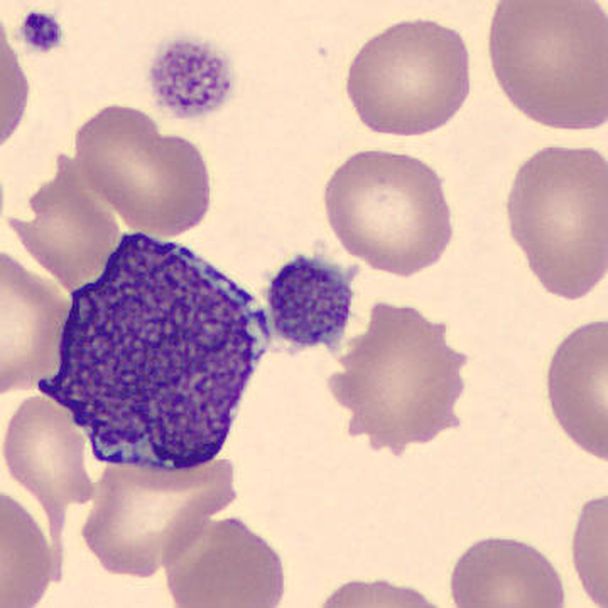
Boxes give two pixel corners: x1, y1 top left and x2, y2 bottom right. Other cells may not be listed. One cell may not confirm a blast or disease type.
Microscope photo of a blood film.
x1=263 y1=255 x2=359 y2=355: giant platelet